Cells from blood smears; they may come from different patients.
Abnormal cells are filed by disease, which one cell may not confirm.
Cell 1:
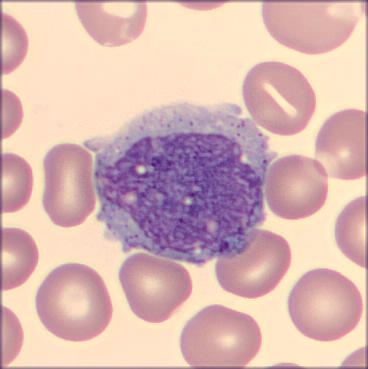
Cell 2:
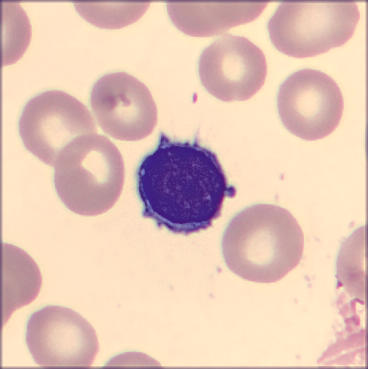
Cell 1: monocyte
Cell 2: chronic lymphocytic leukemia cell